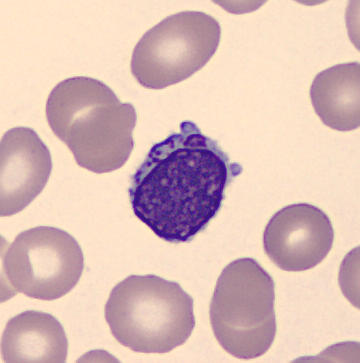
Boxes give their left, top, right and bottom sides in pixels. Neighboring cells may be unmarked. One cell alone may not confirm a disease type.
Stained blood film.
Large granular lymphocyte: left=127, top=121, right=230, bottom=244